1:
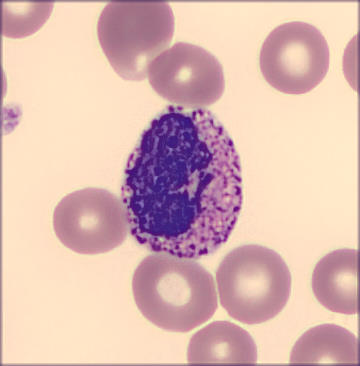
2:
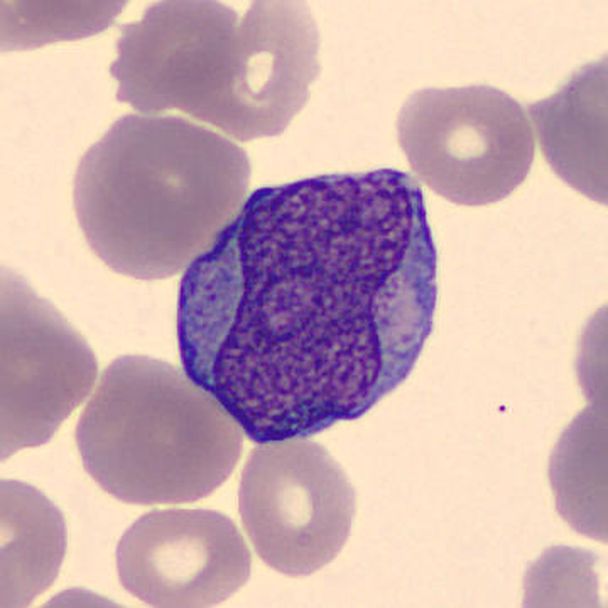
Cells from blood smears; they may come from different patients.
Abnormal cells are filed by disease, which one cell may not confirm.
1: basophil
2: myeloblast